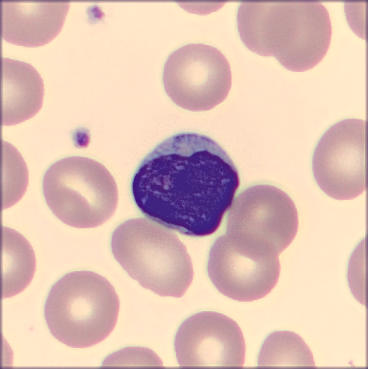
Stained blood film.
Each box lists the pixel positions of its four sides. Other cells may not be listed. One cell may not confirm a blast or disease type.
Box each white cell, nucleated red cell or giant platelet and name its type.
Chronic lymphocytic leukemia cell: left=129, top=129, right=240, bottom=237